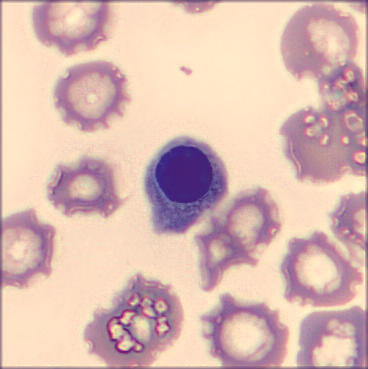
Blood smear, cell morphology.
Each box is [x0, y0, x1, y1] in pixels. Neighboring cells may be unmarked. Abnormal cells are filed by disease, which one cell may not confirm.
[142, 133, 227, 234]: erythroblast